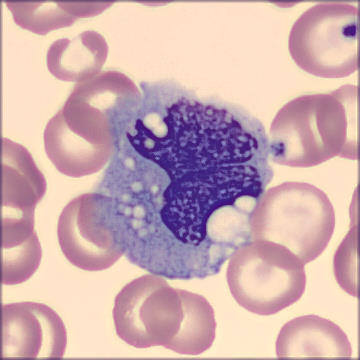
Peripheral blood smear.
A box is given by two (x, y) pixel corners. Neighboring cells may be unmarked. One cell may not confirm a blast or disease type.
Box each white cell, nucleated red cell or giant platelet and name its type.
Monocyte: (90, 77)-(273, 283)